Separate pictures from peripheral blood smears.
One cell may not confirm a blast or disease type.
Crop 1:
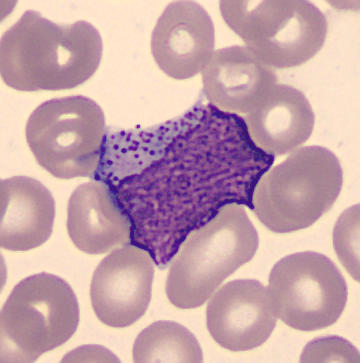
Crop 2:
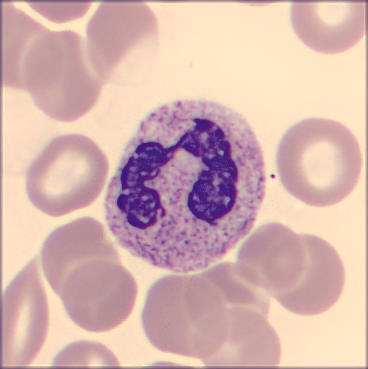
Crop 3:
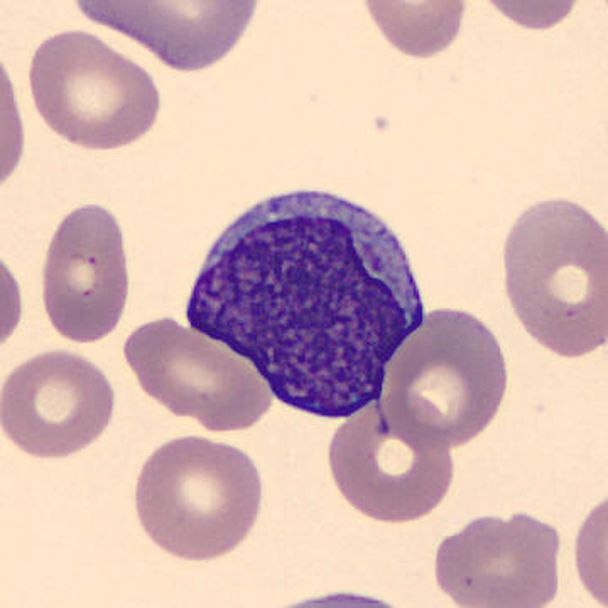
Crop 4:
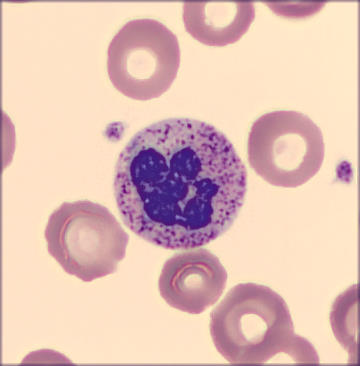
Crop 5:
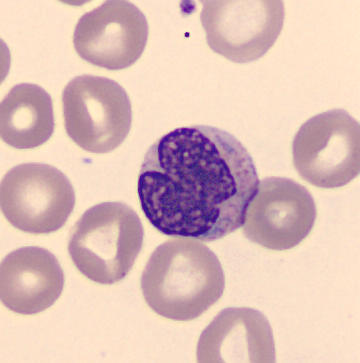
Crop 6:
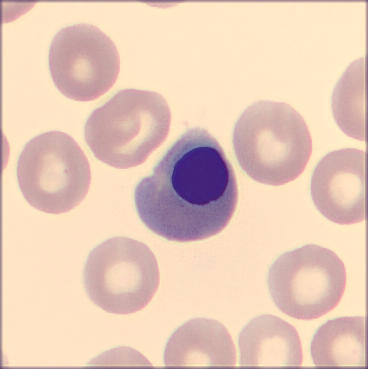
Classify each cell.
Crop 1: promyelocyte
Crop 2: neutrophil
Crop 3: lymphocyte
Crop 4: neutrophil
Crop 5: metamyelocyte
Crop 6: erythroblast